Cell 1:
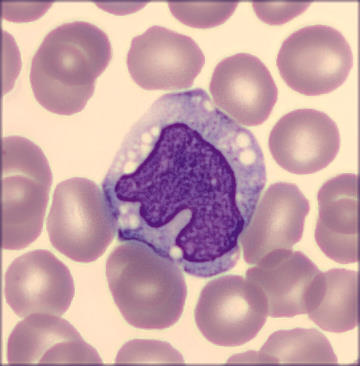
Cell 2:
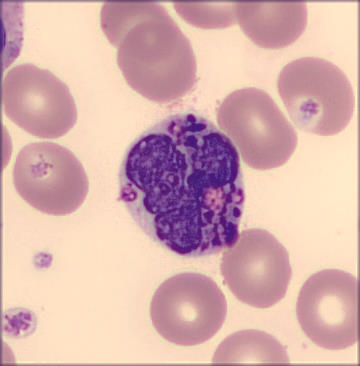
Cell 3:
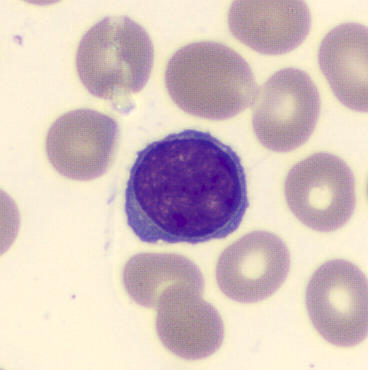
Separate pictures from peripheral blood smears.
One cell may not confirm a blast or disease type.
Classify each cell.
Cell 1: monocyte
Cell 2: basophil
Cell 3: lymphocyte